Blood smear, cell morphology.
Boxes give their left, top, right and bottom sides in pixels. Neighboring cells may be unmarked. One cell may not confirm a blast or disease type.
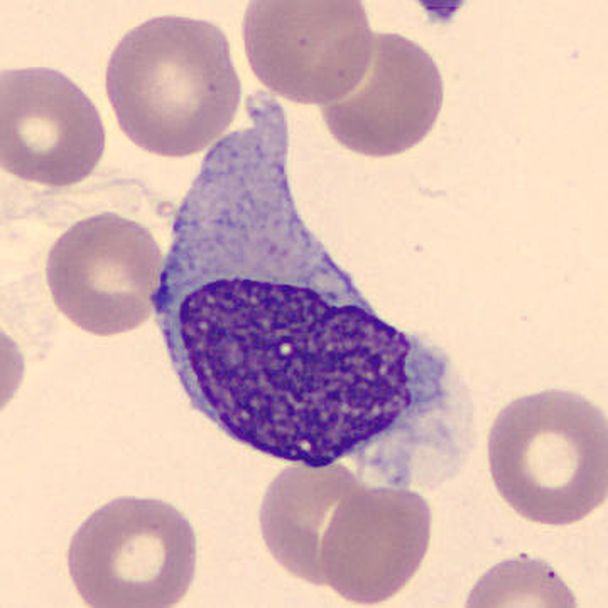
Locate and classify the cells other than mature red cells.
Monoblast: left=149, top=91, right=456, bottom=482